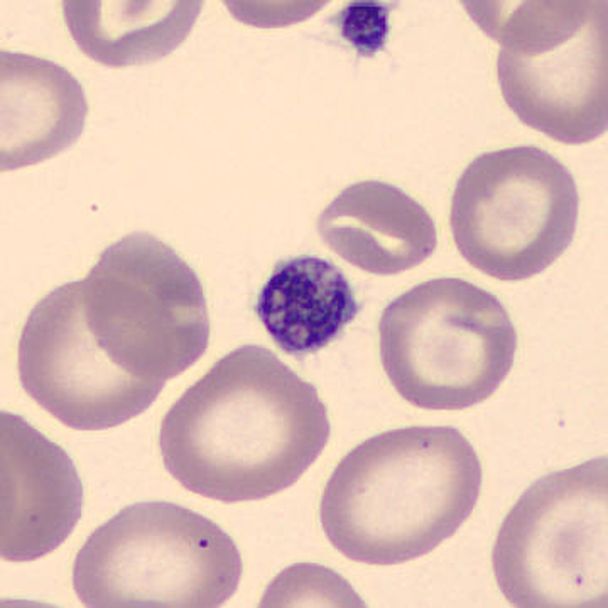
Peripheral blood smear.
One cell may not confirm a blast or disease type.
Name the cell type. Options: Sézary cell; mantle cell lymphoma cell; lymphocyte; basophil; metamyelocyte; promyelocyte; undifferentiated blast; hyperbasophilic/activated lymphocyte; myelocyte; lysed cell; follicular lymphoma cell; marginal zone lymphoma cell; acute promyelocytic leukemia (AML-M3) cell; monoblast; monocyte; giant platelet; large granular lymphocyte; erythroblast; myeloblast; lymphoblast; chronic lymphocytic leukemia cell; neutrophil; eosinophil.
Giant platelet.